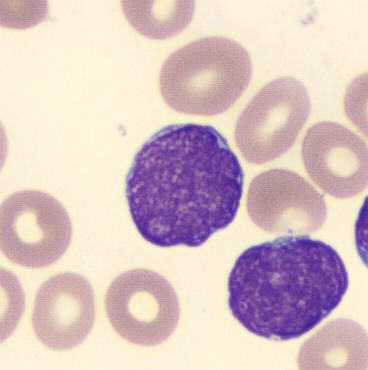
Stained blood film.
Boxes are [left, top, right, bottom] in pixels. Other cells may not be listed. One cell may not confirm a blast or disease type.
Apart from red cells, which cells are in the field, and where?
3 cells are marked: mantle cell lymphoma cell (3).
Mantle cell lymphoma cell: [123, 122, 245, 249]
Mantle cell lymphoma cell: [225, 231, 349, 341]
Mantle cell lymphoma cell: [353, 179, 368, 281]